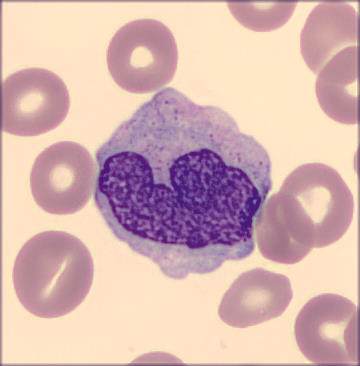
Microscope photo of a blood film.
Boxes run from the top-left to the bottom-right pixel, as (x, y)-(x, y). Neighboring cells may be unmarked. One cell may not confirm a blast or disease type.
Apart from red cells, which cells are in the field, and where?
Monocyte: (93, 87)-(269, 282)